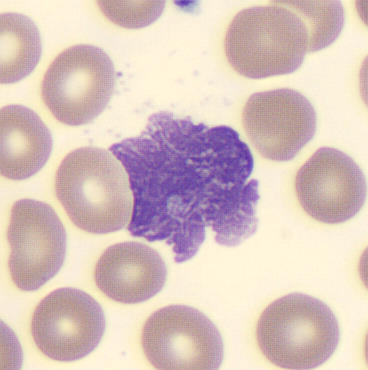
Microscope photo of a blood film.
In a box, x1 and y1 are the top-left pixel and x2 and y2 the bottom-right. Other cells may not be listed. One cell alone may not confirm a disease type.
Lysed cell: x1=110 y1=109 x2=263 y2=265